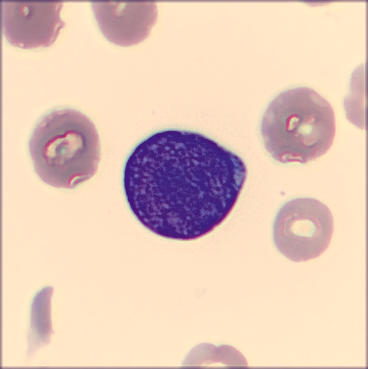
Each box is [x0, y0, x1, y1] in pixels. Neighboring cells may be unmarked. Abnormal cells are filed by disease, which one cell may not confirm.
Stained blood film.
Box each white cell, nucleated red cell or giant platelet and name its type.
Lymphoblast: [120, 123, 247, 241]